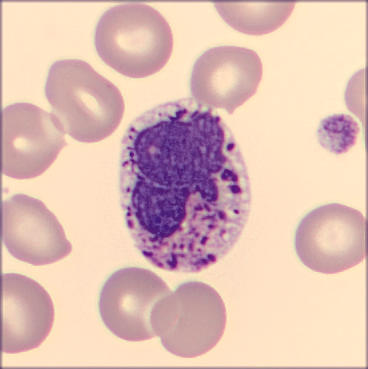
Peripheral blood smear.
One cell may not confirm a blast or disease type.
Basophil.